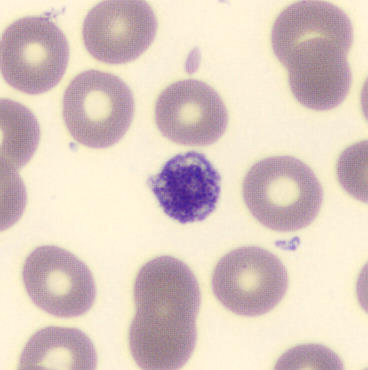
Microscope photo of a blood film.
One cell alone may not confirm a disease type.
Giant platelet.